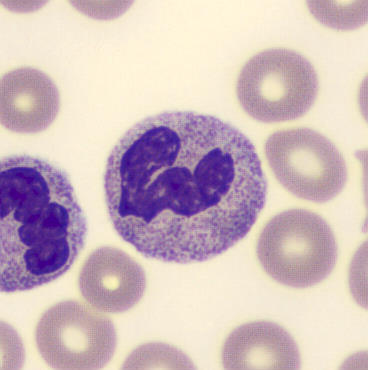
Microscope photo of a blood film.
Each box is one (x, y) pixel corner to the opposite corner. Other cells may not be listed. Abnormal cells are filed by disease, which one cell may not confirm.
Neutrophil: (101, 106) to (269, 266)